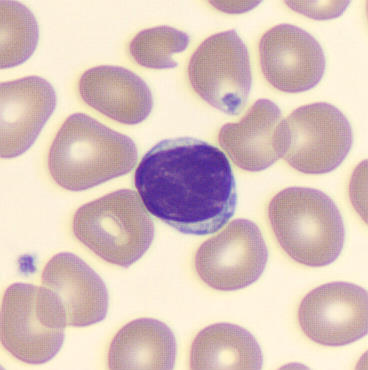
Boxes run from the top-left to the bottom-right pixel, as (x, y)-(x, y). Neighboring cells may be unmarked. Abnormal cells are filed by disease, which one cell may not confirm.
Blood smear, cell morphology.
Chronic lymphocytic leukemia cell: (134, 134)-(239, 237)